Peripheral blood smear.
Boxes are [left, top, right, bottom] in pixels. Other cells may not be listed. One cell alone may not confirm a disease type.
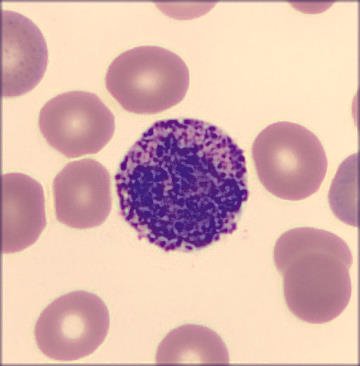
Basophil: [113, 115, 250, 255]